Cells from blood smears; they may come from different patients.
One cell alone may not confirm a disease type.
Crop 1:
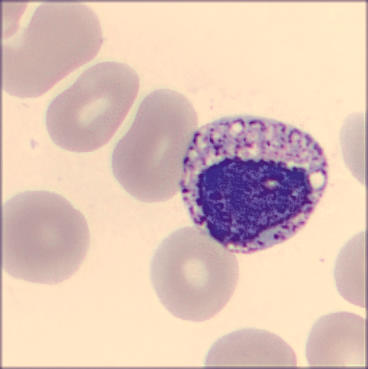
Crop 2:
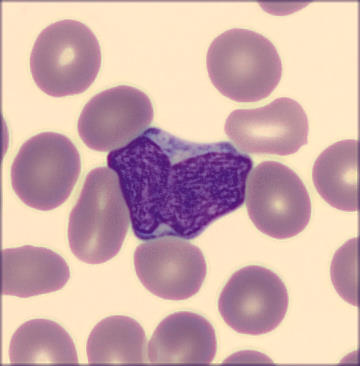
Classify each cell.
Crop 1: basophil
Crop 2: follicular lymphoma cell